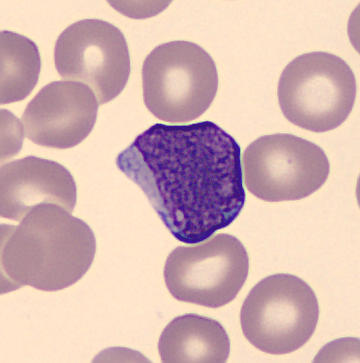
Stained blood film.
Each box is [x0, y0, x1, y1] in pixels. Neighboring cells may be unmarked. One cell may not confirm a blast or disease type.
[115, 119, 247, 244]: lymphoblast